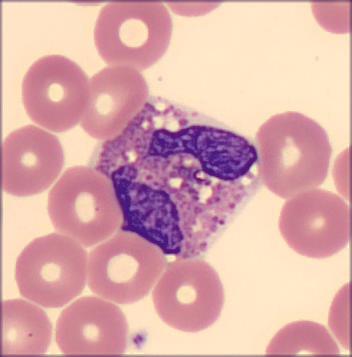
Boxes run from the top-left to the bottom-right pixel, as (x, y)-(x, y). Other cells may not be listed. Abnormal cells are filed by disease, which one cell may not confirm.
Peripheral blood smear.
Eosinophil: (95, 95)-(263, 261)